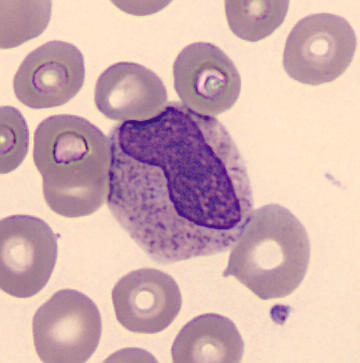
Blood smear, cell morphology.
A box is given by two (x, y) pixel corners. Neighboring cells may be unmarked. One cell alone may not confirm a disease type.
Metamyelocyte: (101, 102)-(253, 264)